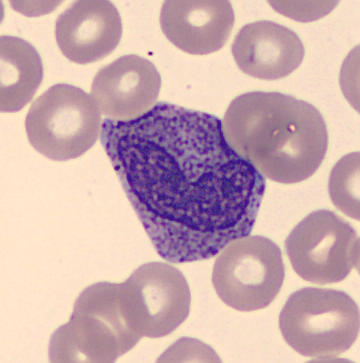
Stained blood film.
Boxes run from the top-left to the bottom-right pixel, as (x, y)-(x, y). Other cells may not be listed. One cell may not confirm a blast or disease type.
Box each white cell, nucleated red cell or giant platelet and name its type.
Metamyelocyte: (99, 101)-(267, 264)